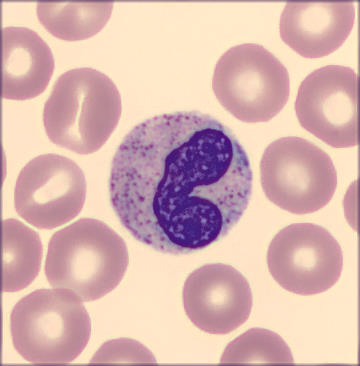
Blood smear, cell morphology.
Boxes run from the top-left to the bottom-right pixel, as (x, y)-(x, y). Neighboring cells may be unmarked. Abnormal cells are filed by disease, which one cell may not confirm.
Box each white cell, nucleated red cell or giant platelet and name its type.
Neutrophil: (107, 107)-(253, 255)